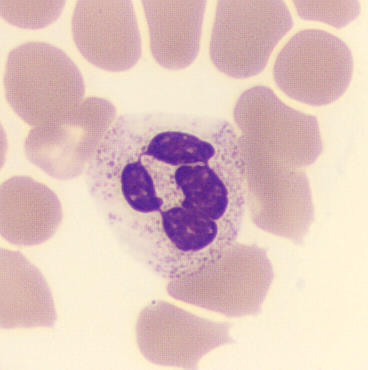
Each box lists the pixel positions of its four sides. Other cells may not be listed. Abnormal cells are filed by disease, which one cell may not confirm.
Peripheral blood smear.
Neutrophil: left=87, top=107, right=246, bottom=280